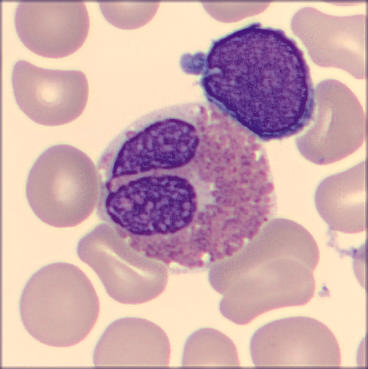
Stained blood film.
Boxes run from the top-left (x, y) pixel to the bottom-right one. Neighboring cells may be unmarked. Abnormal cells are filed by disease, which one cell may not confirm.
Eosinophil: (94, 100) to (275, 273)
Lymphocyte: (175, 29) to (308, 147)